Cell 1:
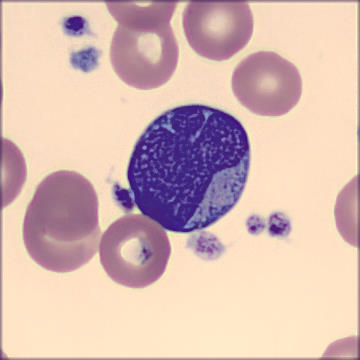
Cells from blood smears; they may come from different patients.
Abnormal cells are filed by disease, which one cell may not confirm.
Myeloblast.
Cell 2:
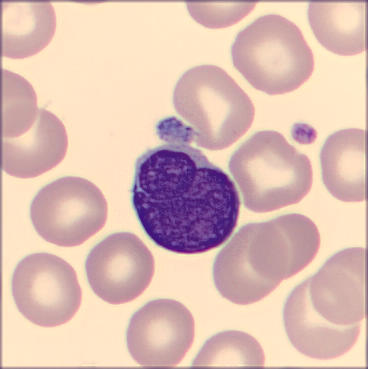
Sézary cell.
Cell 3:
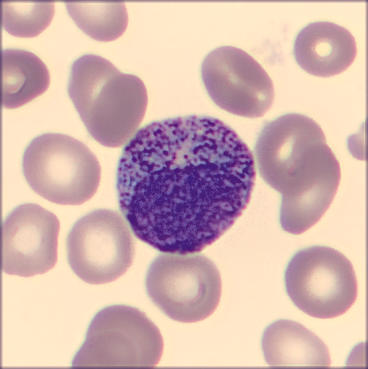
Myelocyte.
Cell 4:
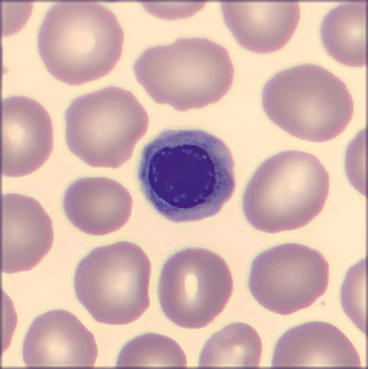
Erythroblast.
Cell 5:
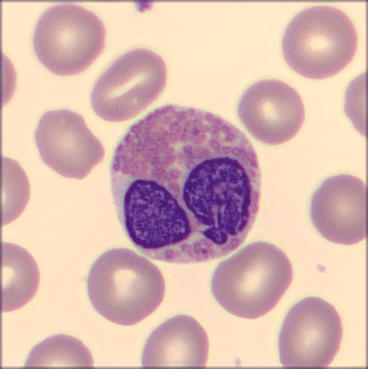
Eosinophil.
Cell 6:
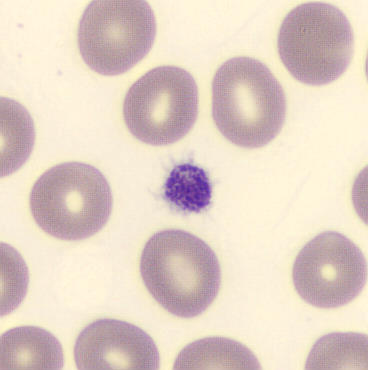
Giant platelet.